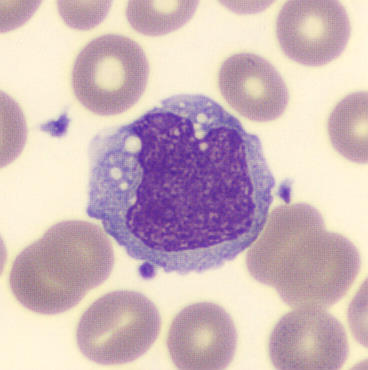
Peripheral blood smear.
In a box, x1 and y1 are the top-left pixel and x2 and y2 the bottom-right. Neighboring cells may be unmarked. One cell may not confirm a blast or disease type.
Monocyte: x1=86 y1=89 x2=275 y2=279